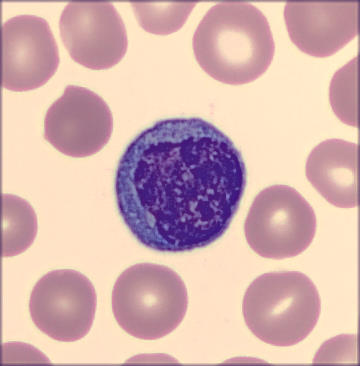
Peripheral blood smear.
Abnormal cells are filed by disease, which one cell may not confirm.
Cell type: hyperbasophilic/activated lymphocyte.